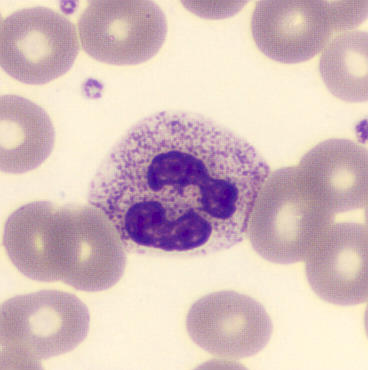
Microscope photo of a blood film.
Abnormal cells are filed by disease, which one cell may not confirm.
Neutrophil.